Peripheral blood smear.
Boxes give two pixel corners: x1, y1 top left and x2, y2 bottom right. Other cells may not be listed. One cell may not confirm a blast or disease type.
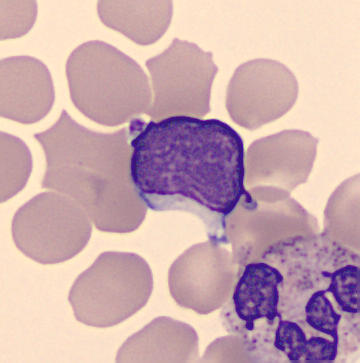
Chronic lymphocytic leukemia cell: x1=128 y1=111 x2=244 y2=222